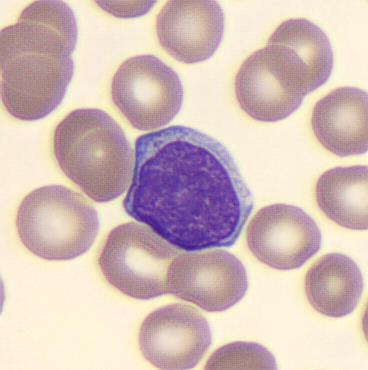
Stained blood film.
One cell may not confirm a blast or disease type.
The cell is a lymphoblast.